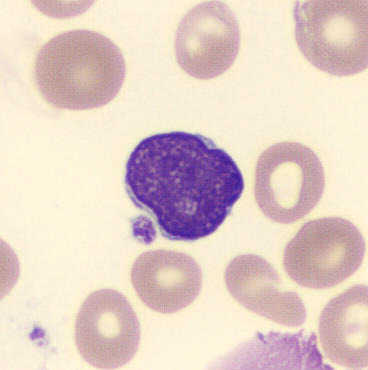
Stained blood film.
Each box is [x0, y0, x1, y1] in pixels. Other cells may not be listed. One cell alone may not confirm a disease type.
Mantle cell lymphoma cell: [123, 128, 246, 241]